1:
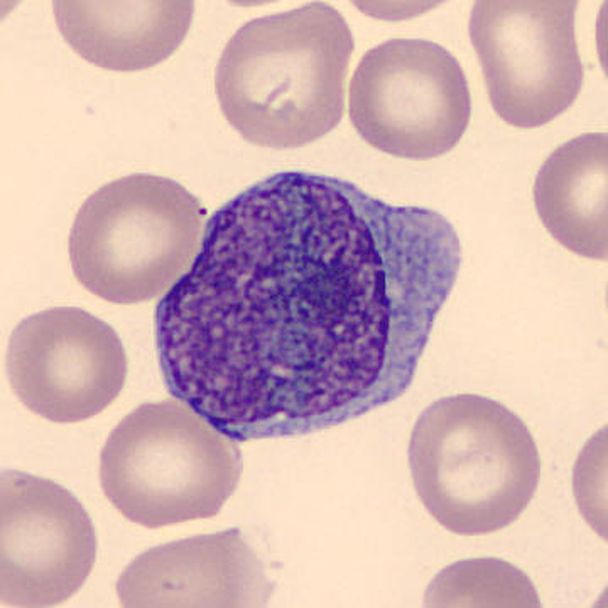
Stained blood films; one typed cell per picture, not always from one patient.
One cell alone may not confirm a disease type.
Myeloblast.
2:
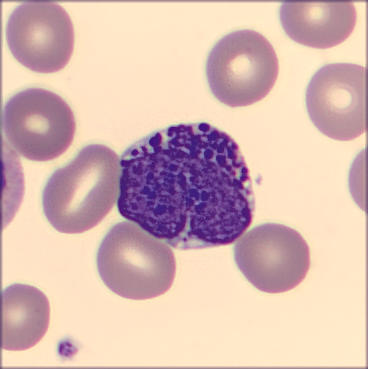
Basophil.